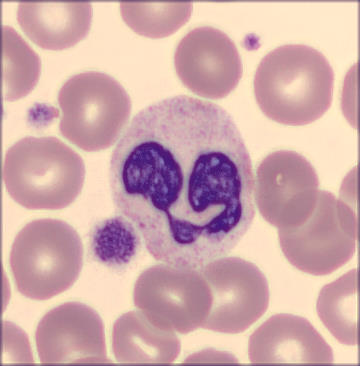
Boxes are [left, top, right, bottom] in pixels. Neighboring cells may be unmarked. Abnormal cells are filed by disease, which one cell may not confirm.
Peripheral blood smear.
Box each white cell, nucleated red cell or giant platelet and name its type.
Neutrophil: [109, 95, 255, 267]